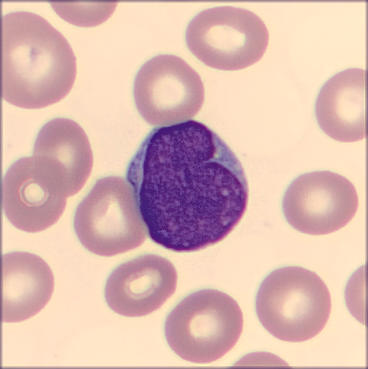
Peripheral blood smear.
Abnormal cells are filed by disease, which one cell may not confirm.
Cell type: lymphoblast.